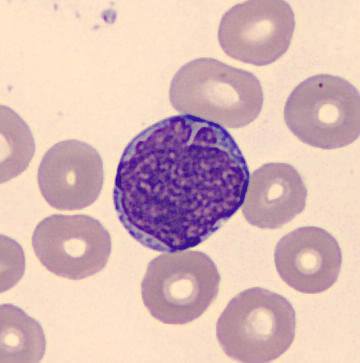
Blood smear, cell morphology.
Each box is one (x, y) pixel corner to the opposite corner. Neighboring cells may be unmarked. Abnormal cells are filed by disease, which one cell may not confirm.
Lymphoblast: (109, 113) to (251, 256)